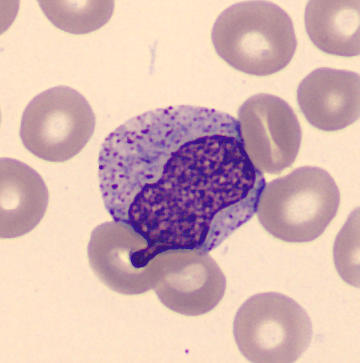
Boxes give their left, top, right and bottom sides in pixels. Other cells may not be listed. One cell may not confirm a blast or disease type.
Microscope photo of a blood film.
Myelocyte: left=94, top=100, right=263, bottom=261